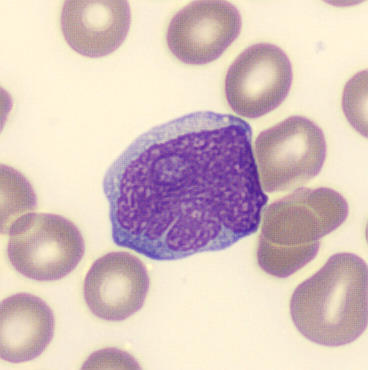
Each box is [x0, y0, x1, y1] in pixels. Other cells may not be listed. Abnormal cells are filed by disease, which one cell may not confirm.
Microscope photo of a blood film.
Lymphoblast: [102, 106, 268, 260]